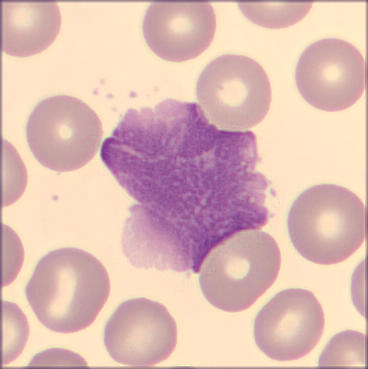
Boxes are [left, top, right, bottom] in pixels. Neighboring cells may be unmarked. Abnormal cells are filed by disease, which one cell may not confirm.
Stained blood film.
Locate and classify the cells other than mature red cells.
Lysed cell: [100, 100, 267, 272]